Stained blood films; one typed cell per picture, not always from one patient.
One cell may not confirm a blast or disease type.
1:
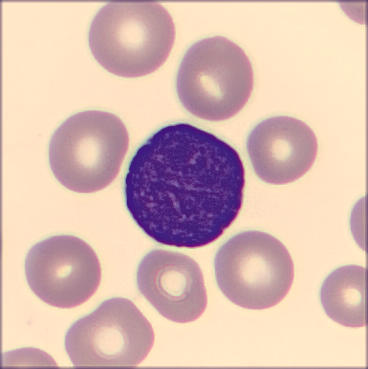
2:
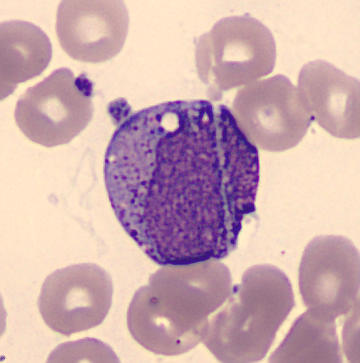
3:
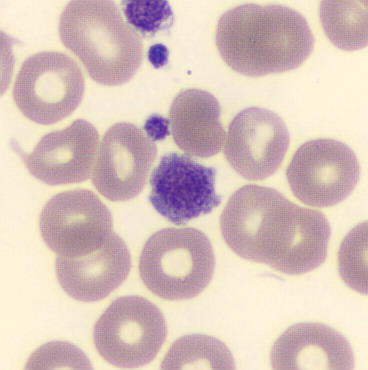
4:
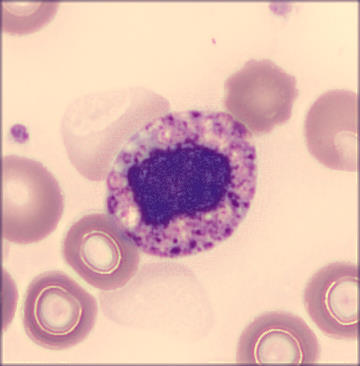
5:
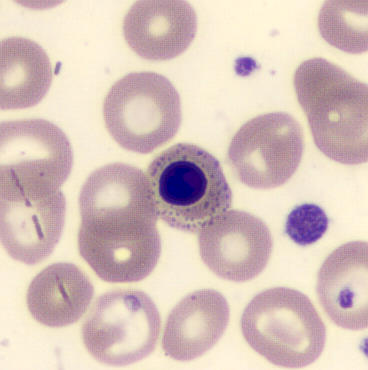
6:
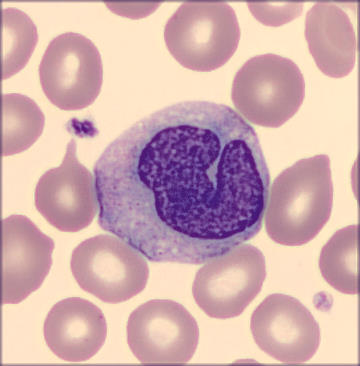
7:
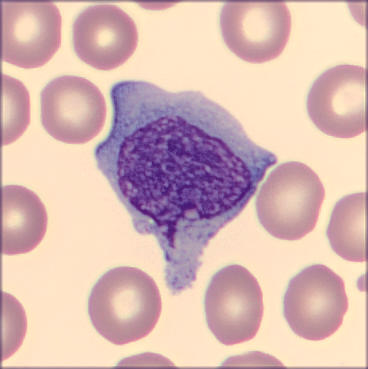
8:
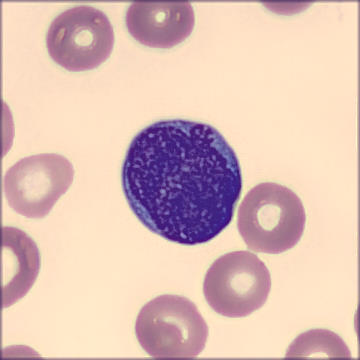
1: lymphoblast
2: promyelocyte
3: giant platelet
4: basophil
5: erythroblast
6: monocyte
7: hyperbasophilic/activated lymphocyte
8: undifferentiated blast